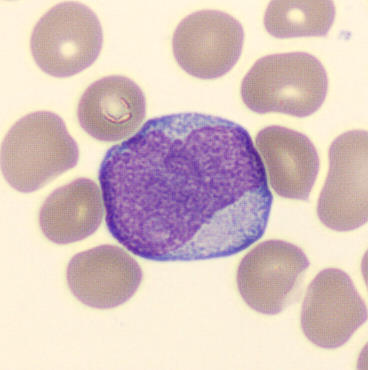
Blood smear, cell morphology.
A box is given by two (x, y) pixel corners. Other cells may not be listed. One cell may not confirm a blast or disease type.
(94, 107)-(274, 264): monoblast